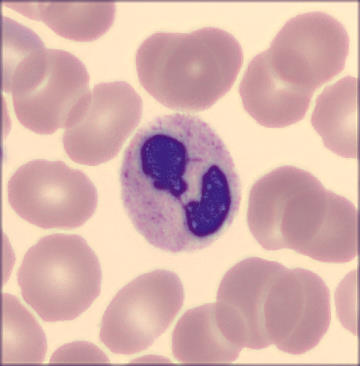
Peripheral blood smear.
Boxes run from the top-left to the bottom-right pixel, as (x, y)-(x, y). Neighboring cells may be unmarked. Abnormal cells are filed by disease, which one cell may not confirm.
(118, 114)-(241, 255): neutrophil